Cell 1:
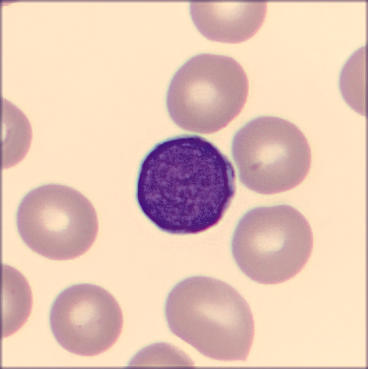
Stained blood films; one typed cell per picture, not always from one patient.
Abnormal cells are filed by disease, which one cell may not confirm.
Lymphoblast.
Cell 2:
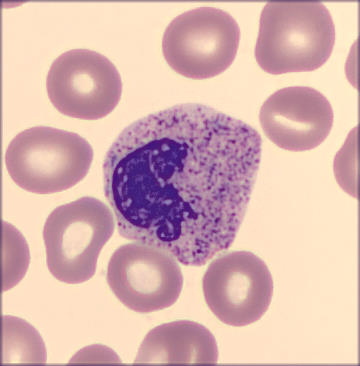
Neutrophil.